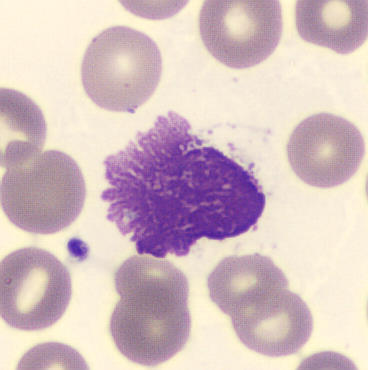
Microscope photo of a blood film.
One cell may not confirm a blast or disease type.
This is a lysed cell.